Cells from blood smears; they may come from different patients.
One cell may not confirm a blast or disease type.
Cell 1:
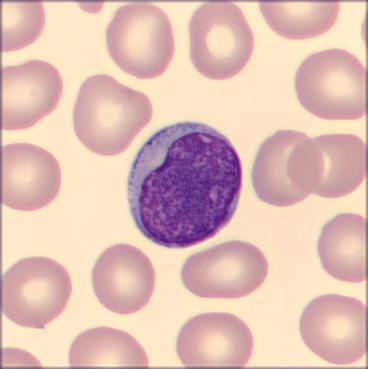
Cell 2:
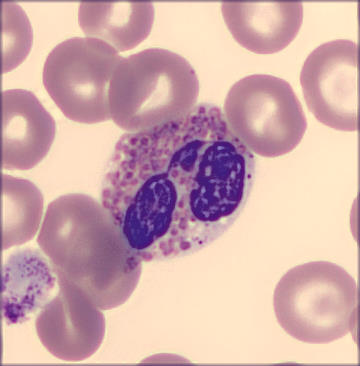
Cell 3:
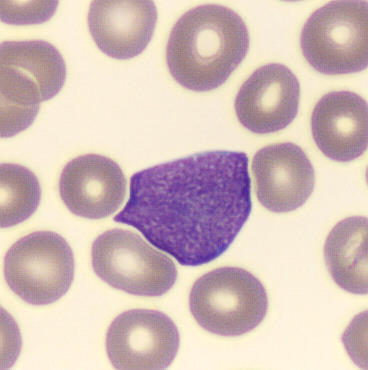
Cell 1: lymphocyte
Cell 2: eosinophil
Cell 3: undifferentiated blast